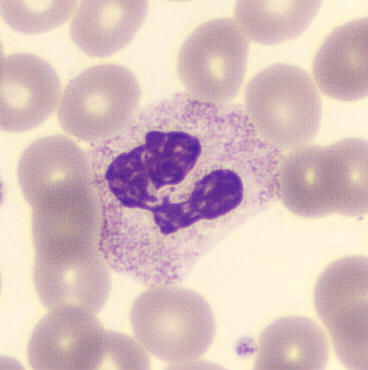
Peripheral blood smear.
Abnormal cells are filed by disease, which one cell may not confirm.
Classified as a neutrophil.